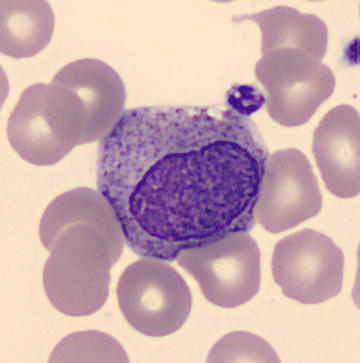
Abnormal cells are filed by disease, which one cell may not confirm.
Microscope photo of a blood film.
Myelocyte.